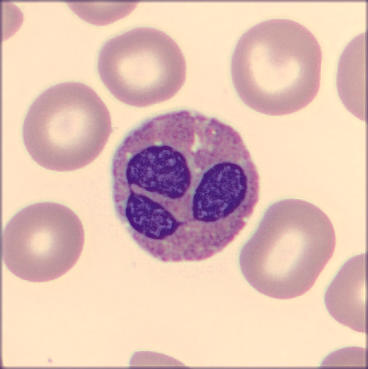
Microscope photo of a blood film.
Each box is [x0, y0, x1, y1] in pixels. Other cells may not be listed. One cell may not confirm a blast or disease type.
Eosinophil: [109, 109, 260, 263]